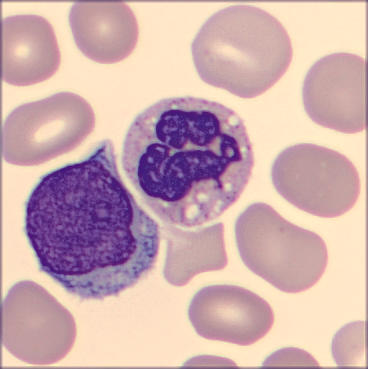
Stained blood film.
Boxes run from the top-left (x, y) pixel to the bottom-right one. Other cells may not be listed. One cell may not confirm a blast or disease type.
(25, 145) to (158, 287): undifferentiated blast
(121, 93) to (256, 230): neutrophil